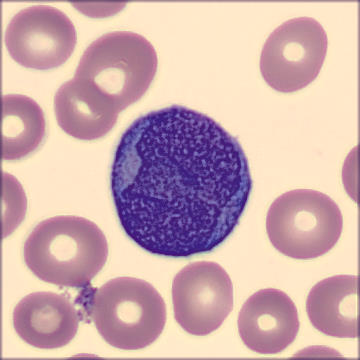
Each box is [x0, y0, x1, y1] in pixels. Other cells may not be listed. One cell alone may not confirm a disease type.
Microscope photo of a blood film.
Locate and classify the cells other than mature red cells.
Acute promyelocytic leukemia (AML-M3) cell: [107, 104, 254, 259]